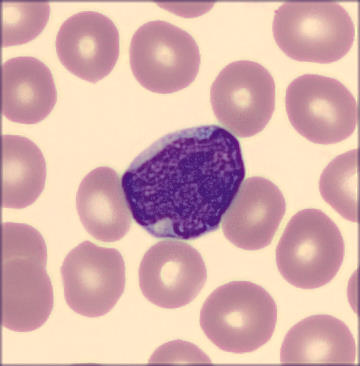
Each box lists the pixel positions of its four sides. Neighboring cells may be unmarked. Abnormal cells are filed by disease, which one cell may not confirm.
Stained blood film.
Follicular lymphoma cell: left=120, top=122, right=247, bottom=240